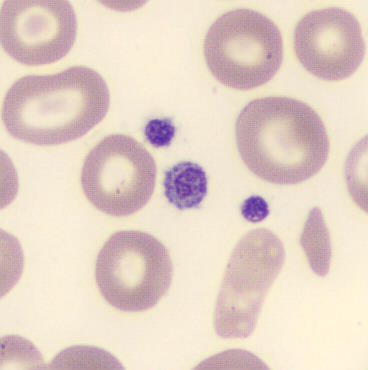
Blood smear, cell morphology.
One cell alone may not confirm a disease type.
Classified as a giant platelet.